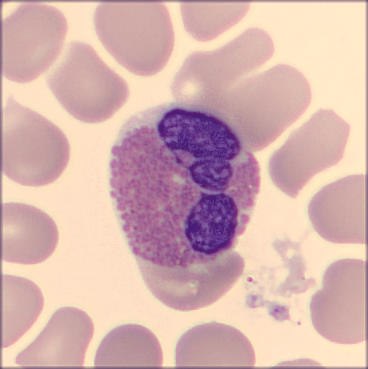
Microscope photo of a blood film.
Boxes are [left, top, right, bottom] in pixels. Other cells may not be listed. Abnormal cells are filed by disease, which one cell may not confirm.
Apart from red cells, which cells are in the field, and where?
Eosinophil: [105, 99, 260, 312]